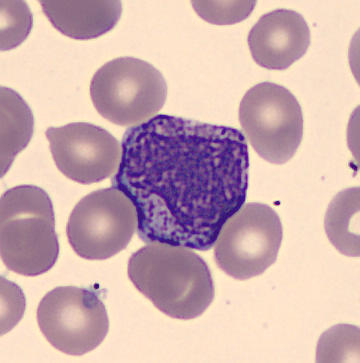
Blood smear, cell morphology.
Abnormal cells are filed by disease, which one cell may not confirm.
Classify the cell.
The cell is a myelocyte.